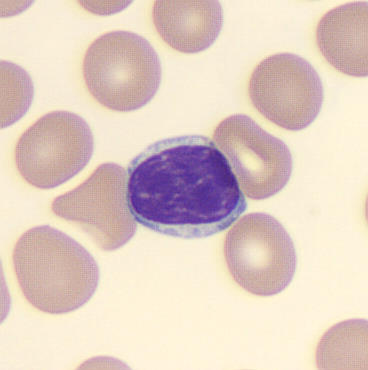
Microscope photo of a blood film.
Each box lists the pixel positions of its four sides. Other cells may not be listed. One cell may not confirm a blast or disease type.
left=123, top=133, right=246, bottom=242: chronic lymphocytic leukemia cell